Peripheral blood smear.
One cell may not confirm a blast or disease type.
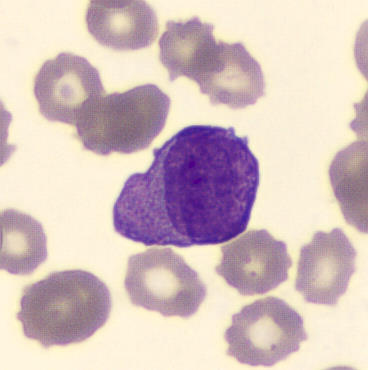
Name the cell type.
The cell is an acute promyelocytic leukemia (AML-M3) cell.